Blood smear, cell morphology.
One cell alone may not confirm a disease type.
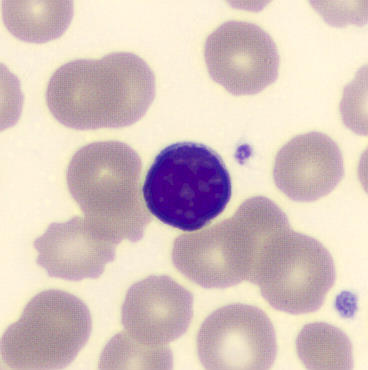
Classified as a chronic lymphocytic leukemia cell.